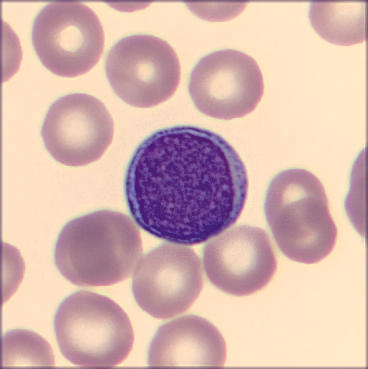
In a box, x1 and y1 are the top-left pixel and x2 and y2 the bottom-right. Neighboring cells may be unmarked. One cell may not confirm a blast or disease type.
Stained blood film.
Undifferentiated blast: x1=122 y1=123 x2=248 y2=246